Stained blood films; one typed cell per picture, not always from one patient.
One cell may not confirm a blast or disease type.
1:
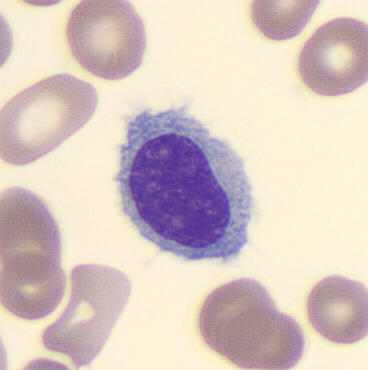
Hyperbasophilic/activated lymphocyte.
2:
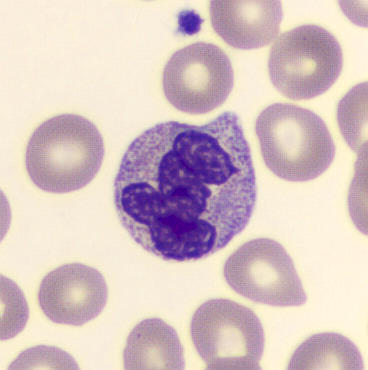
Neutrophil.
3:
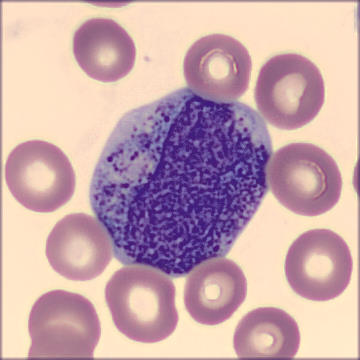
Promyelocyte.
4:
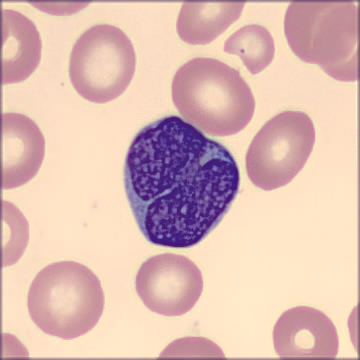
Undifferentiated blast.
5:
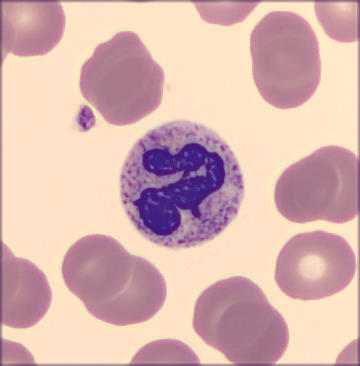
Neutrophil.
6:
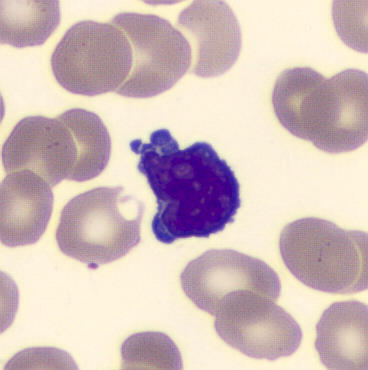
Lymphocyte.